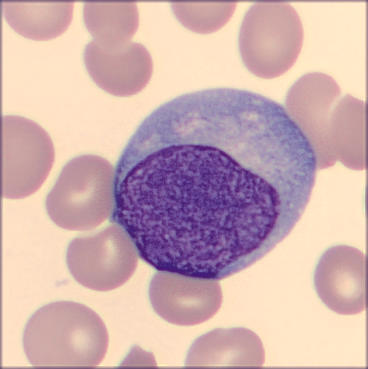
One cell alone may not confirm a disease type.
Microscope photo of a blood film.
The cell is a hyperbasophilic/activated lymphocyte.